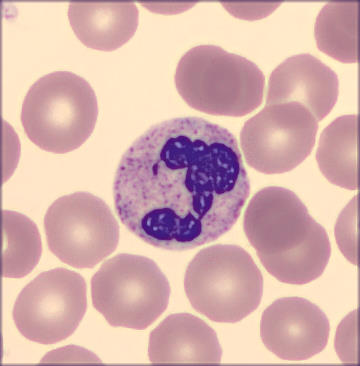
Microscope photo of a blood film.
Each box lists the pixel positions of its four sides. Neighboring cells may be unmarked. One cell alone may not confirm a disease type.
left=111, top=115, right=250, bottom=254: neutrophil